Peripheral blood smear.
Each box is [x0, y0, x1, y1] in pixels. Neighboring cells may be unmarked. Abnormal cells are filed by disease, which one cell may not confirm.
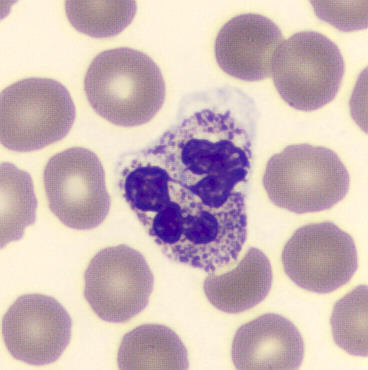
[118, 92, 259, 277]: neutrophil